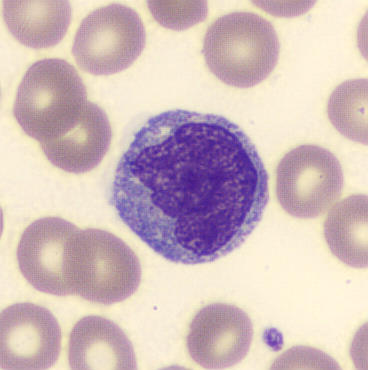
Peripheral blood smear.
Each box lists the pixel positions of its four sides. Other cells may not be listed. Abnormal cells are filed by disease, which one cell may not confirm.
Monocyte: left=107, top=105, right=271, bottom=267